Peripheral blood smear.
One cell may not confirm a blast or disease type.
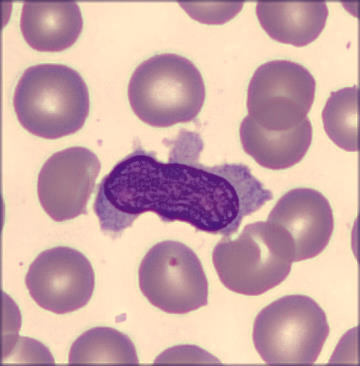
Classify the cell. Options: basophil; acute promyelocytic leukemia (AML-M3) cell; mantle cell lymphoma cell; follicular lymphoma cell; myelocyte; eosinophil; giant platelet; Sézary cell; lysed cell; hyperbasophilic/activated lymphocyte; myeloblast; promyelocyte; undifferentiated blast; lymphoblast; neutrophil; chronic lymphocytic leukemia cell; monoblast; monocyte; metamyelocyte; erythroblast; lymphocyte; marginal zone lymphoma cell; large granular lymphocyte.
The cell is a follicular lymphoma cell.